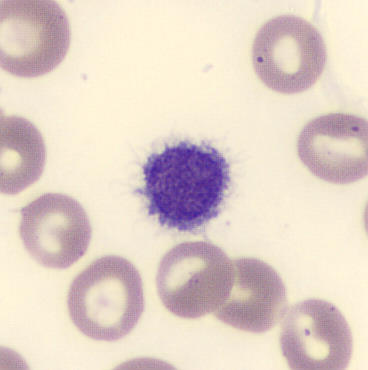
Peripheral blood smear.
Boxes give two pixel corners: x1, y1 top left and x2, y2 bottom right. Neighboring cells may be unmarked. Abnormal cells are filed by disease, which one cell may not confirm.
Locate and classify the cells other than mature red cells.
Giant platelet: x1=140 y1=135 x2=232 y2=234